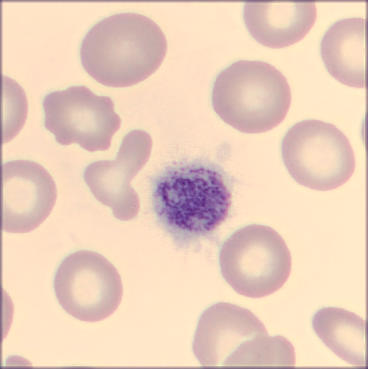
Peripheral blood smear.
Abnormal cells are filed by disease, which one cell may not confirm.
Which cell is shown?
The cell is a giant platelet.